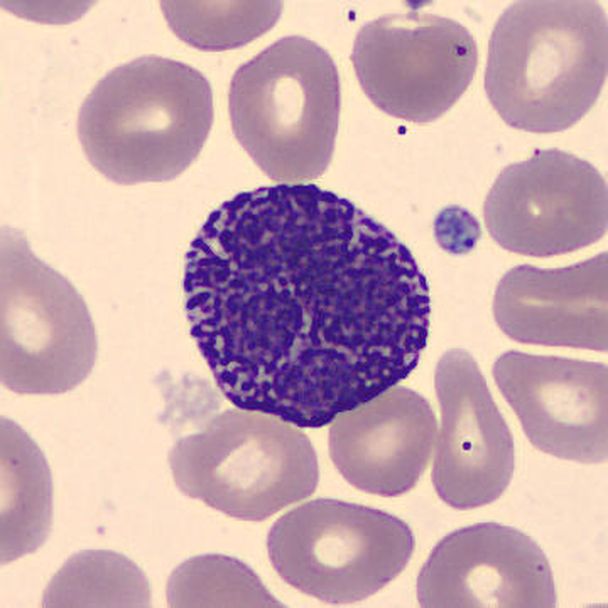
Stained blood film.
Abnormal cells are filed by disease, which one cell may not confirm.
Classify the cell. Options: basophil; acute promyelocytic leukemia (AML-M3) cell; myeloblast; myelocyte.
Basophil.